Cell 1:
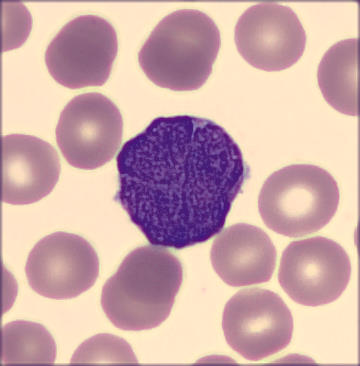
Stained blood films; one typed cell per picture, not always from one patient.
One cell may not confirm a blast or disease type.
Acute promyelocytic leukemia (AML-M3) cell.
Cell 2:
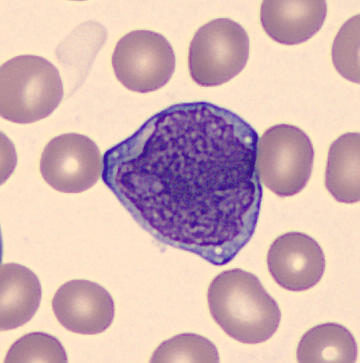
Lymphoblast.
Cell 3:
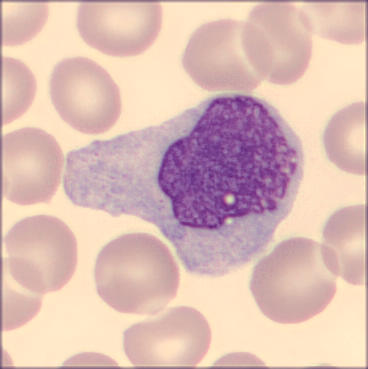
Monocyte.
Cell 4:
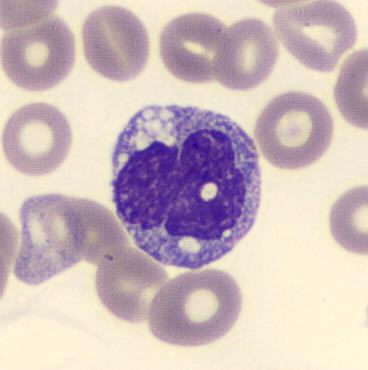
Monocyte.
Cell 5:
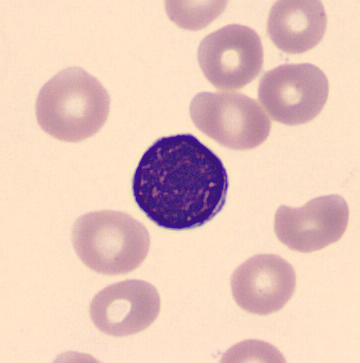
Lymphocyte.
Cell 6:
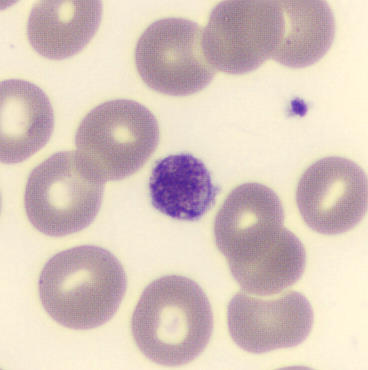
Giant platelet.